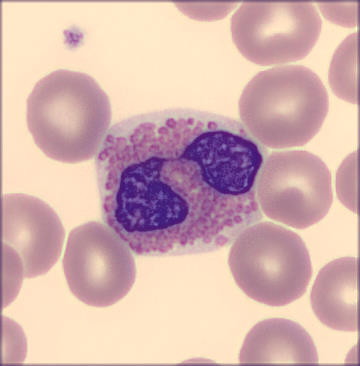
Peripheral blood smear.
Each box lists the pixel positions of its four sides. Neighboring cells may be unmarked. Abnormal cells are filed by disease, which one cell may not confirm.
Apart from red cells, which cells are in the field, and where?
Eosinophil: left=95, top=103, right=263, bottom=257